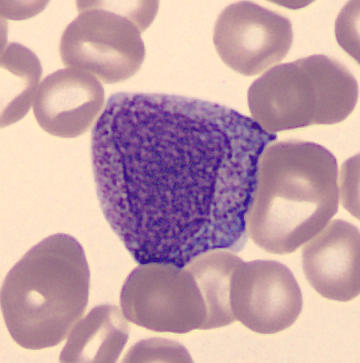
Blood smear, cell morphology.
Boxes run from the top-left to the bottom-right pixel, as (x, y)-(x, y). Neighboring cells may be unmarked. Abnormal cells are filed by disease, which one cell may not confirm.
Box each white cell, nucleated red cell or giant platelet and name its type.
Promyelocyte: (89, 87)-(265, 269)